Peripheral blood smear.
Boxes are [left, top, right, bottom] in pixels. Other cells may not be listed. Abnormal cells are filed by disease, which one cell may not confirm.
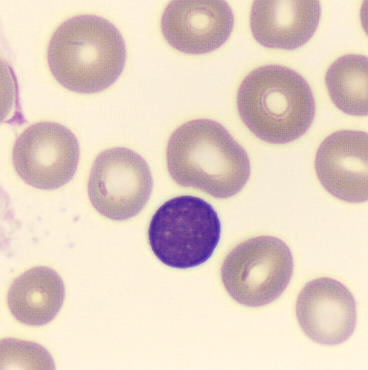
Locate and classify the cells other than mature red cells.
Follicular lymphoma cell: [146, 193, 223, 271]